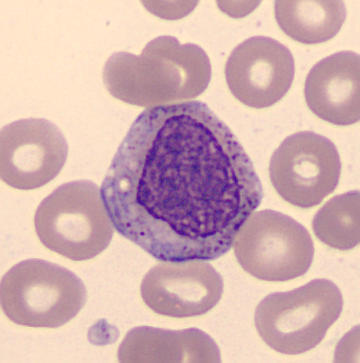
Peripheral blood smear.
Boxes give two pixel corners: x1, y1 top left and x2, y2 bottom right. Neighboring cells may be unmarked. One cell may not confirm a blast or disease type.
Myelocyte: x1=99 y1=100 x2=262 y2=263